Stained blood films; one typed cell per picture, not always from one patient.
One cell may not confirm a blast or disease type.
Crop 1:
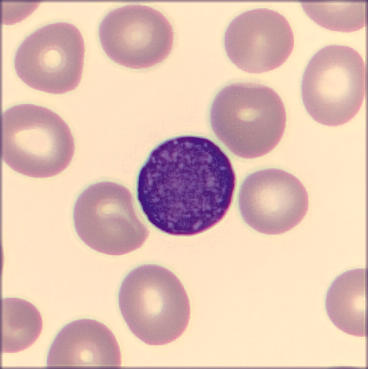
Lymphoblast.
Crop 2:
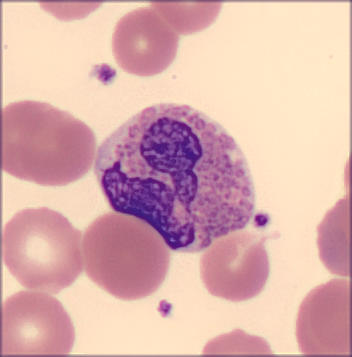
Eosinophil.
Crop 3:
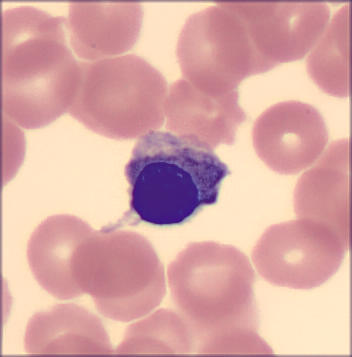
Erythroblast.
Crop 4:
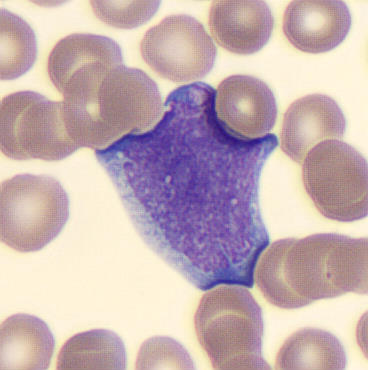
Myeloblast.